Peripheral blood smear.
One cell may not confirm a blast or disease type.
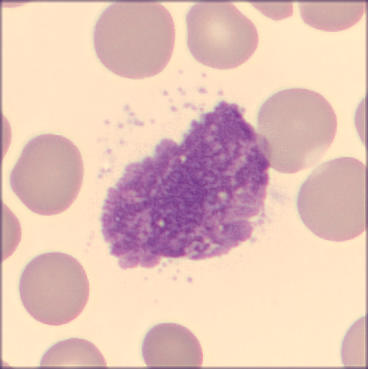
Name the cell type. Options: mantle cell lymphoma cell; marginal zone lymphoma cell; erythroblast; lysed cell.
Lysed cell.